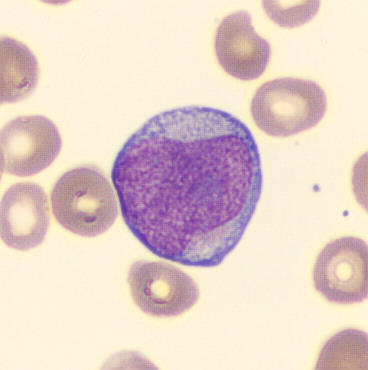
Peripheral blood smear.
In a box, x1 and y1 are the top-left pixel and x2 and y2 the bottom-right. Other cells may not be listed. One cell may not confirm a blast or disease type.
x1=109 y1=101 x2=267 y2=269: acute promyelocytic leukemia (AML-M3) cell